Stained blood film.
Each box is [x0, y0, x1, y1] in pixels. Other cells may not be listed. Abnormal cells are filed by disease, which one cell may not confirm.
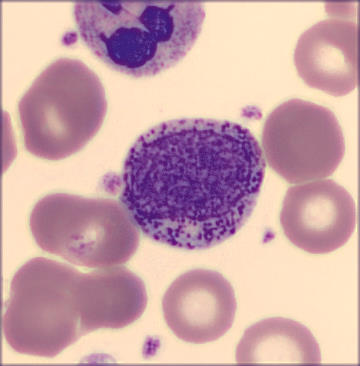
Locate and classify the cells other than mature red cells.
Neutrophil: [70, 0, 198, 54]
Myelocyte: [118, 115, 266, 251]